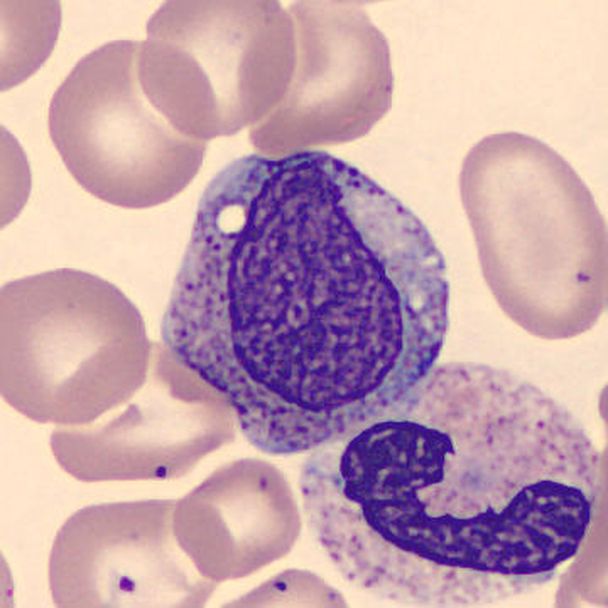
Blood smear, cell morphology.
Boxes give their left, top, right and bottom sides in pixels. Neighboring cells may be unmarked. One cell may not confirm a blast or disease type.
left=157, top=145, right=454, bottom=457: promyelocyte
left=305, top=359, right=604, bottom=608: neutrophil